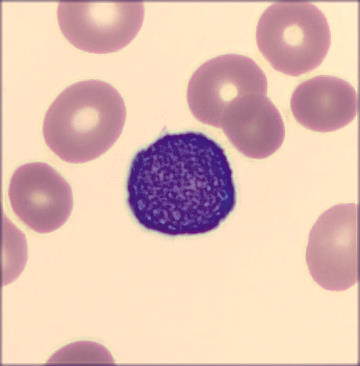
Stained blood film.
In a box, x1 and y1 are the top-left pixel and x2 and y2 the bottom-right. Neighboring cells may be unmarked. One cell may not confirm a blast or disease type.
Lymphoblast: x1=124 y1=130 x2=237 y2=237